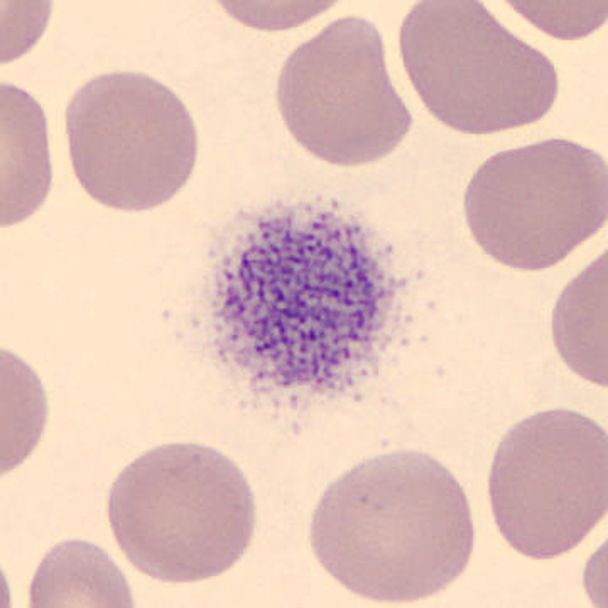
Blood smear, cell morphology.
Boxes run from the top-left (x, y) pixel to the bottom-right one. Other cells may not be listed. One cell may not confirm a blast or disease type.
Giant platelet: (207, 192) to (399, 415)